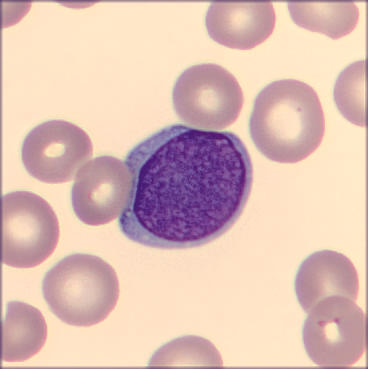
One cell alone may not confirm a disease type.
Peripheral blood smear.
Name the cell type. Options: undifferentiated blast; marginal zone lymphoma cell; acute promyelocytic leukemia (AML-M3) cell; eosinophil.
Undifferentiated blast.